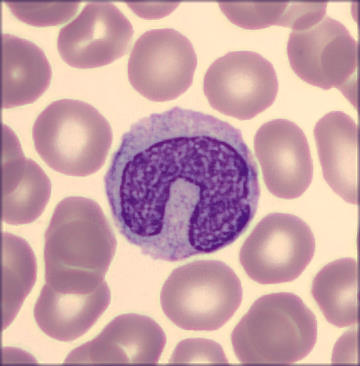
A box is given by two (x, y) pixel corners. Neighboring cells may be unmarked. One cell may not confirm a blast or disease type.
Peripheral blood smear.
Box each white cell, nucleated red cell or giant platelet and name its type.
Monocyte: (103, 106)-(261, 263)